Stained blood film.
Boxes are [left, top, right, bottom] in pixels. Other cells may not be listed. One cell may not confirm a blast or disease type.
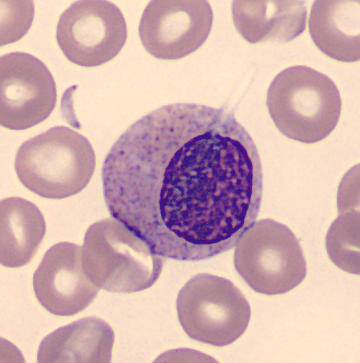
Myelocyte: [100, 101, 265, 263]